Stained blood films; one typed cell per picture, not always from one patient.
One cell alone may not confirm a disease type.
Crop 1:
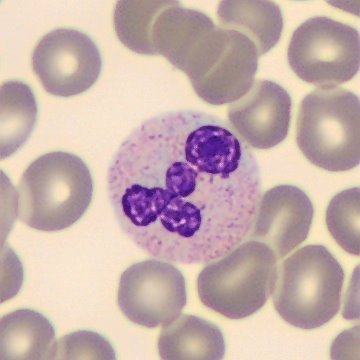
Neutrophil.
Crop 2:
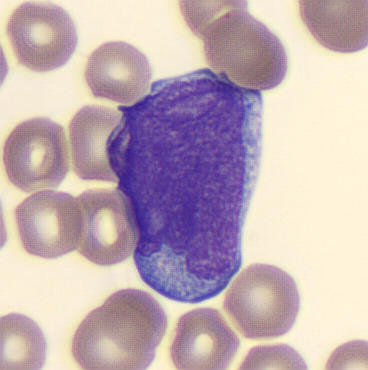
Undifferentiated blast.
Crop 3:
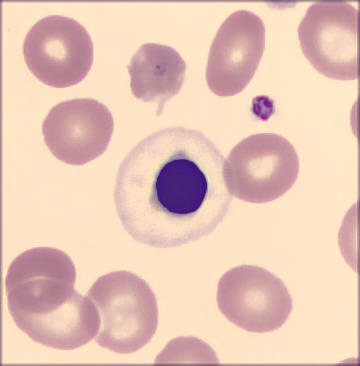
Erythroblast.
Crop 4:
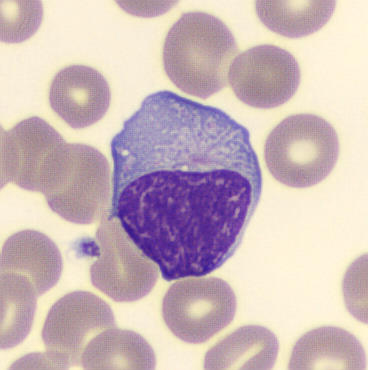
Hyperbasophilic/activated lymphocyte.
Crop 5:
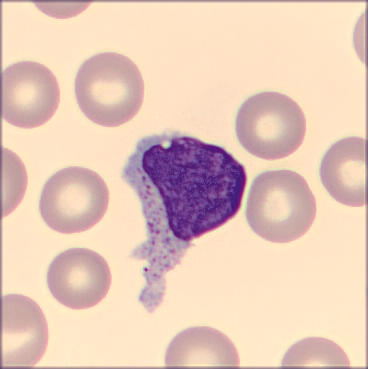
Large granular lymphocyte.
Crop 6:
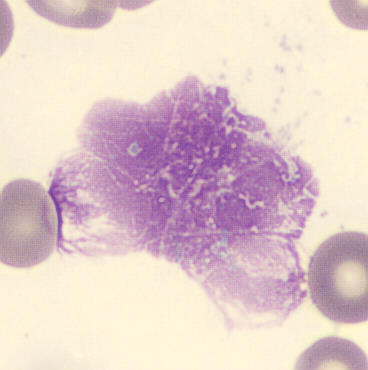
Lysed cell.
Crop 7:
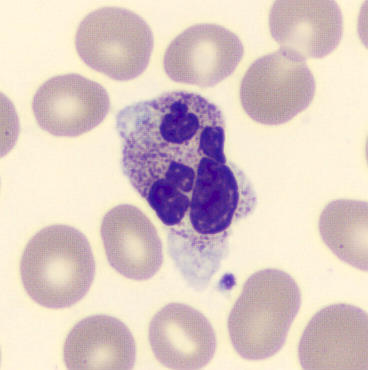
Neutrophil.
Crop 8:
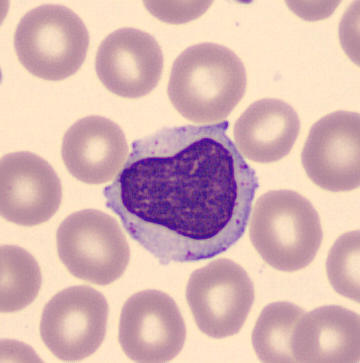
Large granular lymphocyte.